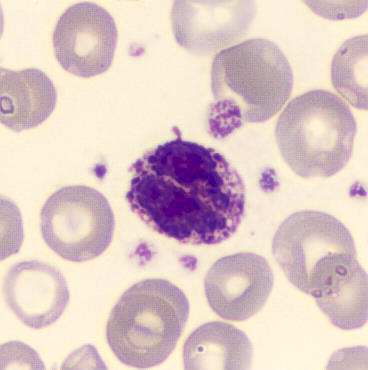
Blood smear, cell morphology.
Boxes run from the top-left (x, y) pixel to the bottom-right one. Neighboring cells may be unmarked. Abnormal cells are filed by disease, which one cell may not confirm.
(125, 136) to (247, 246): basophil